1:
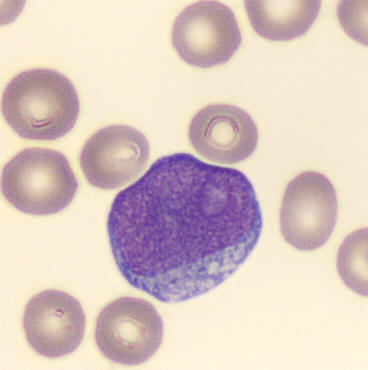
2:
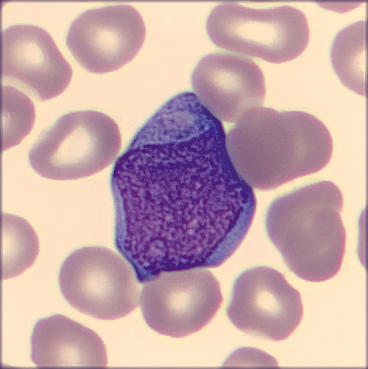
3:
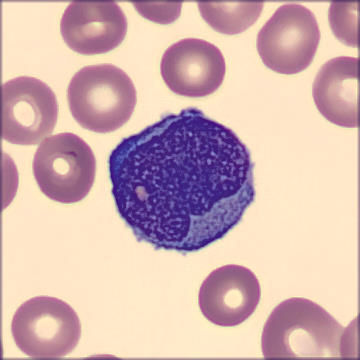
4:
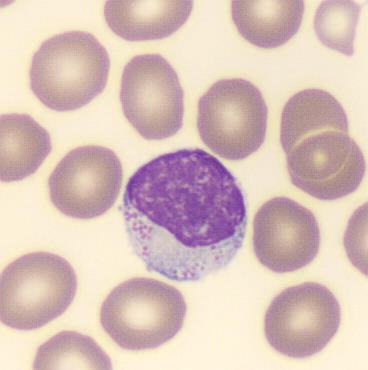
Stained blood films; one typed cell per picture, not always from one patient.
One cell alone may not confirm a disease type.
1: undifferentiated blast
2: myeloblast
3: acute promyelocytic leukemia (AML-M3) cell
4: large granular lymphocyte